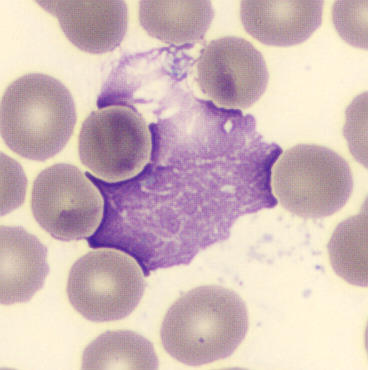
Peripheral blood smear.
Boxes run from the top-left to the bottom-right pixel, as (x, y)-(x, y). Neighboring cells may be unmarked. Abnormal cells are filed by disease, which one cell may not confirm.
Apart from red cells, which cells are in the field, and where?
Lysed cell: (83, 70)-(273, 270)